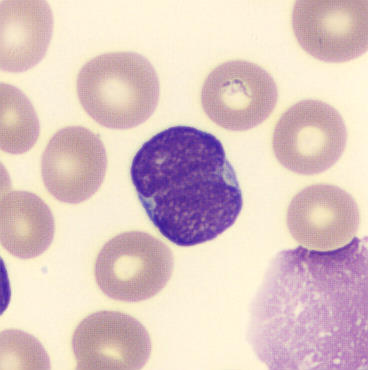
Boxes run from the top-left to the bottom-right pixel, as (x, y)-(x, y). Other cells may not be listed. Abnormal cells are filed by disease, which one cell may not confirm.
Stained blood film.
(128, 122)-(245, 249): mantle cell lymphoma cell
(226, 224)-(349, 370): lysed cell